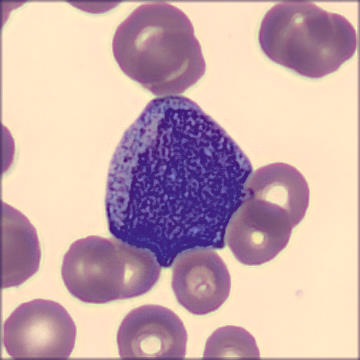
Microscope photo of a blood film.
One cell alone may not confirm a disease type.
Acute promyelocytic leukemia (AML-M3) cell.